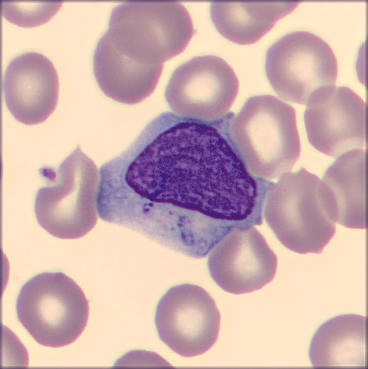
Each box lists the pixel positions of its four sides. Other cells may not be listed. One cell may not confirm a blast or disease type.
Microscope photo of a blood film.
Hyperbasophilic/activated lymphocyte: left=95, top=106, right=265, bottom=258